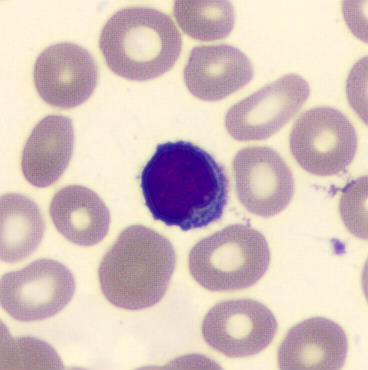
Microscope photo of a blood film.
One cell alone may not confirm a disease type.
Classified as a lymphocyte.